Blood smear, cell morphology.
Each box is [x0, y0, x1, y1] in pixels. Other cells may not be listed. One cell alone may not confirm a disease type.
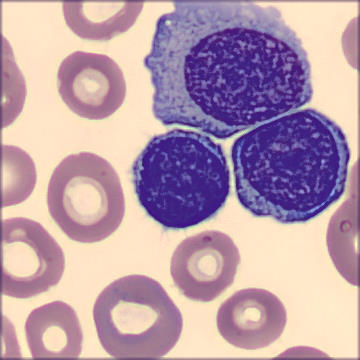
[130, 126, 232, 230]: lymphocyte
[145, 2, 314, 142]: hyperbasophilic/activated lymphocyte
[231, 107, 351, 225]: lymphocyte
3 cells are marked: lymphocyte (2) and hyperbasophilic/activated lymphocyte (1).